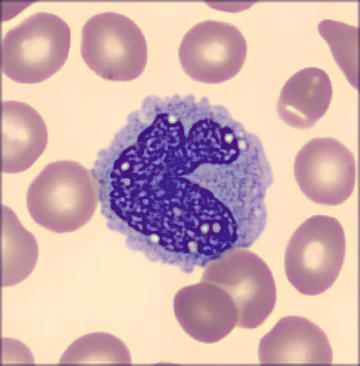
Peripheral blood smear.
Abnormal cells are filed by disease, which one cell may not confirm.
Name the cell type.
Monocyte.